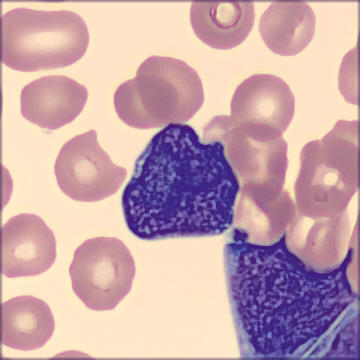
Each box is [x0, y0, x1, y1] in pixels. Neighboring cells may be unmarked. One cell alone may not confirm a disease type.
Stained blood film.
Lymphoblast: [121, 121, 239, 242]